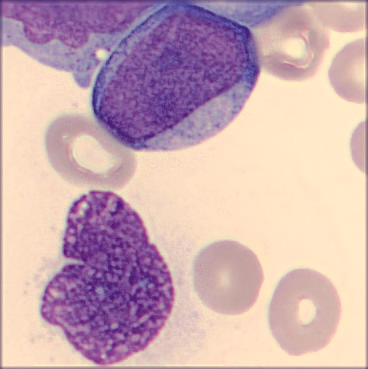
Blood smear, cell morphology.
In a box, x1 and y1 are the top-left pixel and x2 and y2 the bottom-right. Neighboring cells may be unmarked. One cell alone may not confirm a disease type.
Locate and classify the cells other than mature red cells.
Lysed cell: x1=37 y1=184 x2=185 y2=365
Monoblast: x1=90 y1=3 x2=260 y2=154